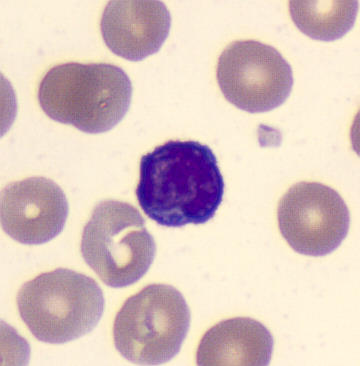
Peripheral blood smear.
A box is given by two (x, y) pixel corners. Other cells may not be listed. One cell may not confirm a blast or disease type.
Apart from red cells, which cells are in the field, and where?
Lymphocyte: (133, 134)-(225, 230)